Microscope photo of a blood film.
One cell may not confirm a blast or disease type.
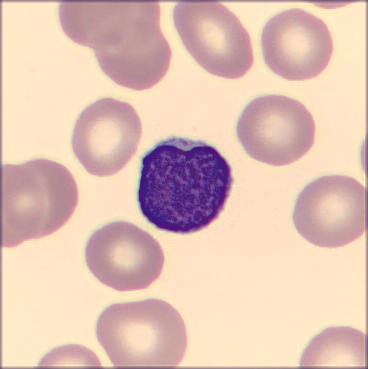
Classified as a chronic lymphocytic leukemia cell.